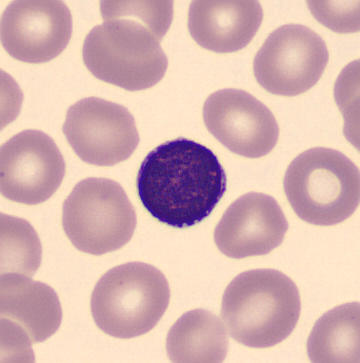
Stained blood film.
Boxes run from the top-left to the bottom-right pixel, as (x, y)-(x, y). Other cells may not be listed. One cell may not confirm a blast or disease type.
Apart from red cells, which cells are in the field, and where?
Chronic lymphocytic leukemia cell: (135, 135)-(228, 228)